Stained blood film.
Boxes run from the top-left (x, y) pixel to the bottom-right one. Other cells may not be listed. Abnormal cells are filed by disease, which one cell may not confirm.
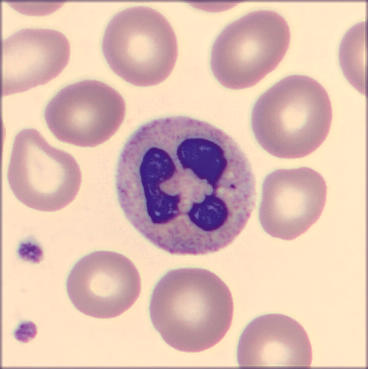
Neutrophil: (113, 114) to (256, 258)